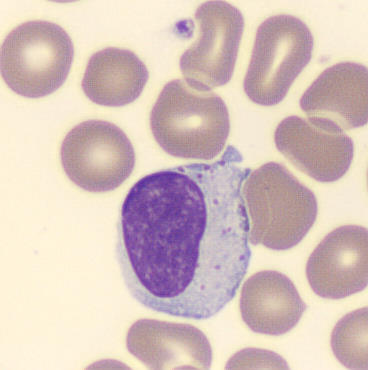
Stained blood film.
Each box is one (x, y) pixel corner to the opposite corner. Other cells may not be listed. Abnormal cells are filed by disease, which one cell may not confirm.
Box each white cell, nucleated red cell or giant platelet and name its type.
Large granular lymphocyte: (114, 149) to (257, 324)